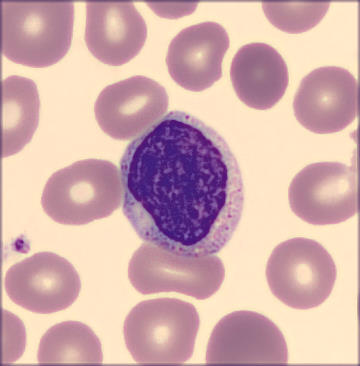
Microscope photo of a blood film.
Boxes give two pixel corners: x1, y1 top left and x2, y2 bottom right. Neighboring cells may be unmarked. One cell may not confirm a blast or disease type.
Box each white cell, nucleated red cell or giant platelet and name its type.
Myelocyte: x1=119 y1=110 x2=246 y2=259